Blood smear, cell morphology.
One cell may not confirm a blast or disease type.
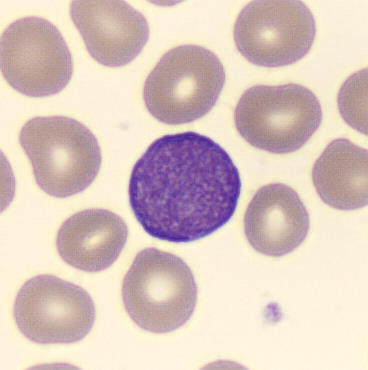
Undifferentiated blast.